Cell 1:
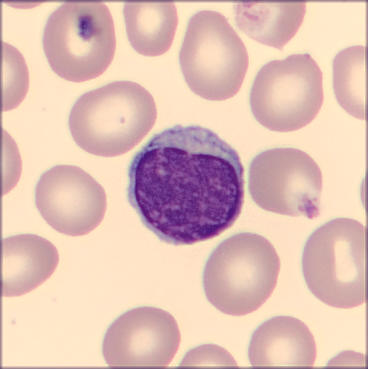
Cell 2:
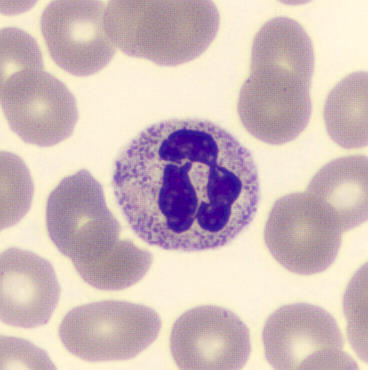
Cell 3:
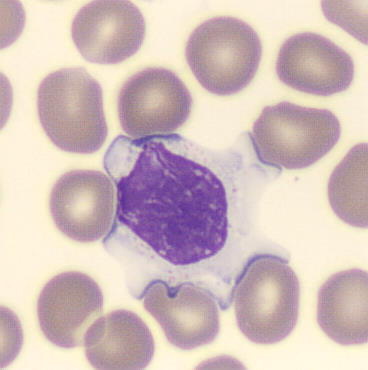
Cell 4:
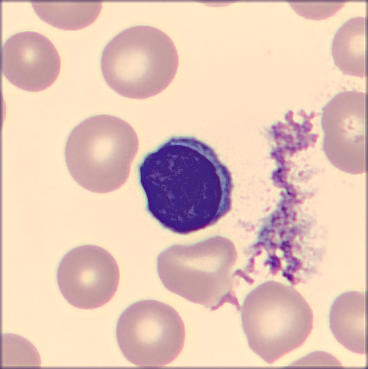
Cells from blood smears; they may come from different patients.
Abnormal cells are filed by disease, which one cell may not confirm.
Cell 1: lymphocyte
Cell 2: neutrophil
Cell 3: large granular lymphocyte
Cell 4: chronic lymphocytic leukemia cell